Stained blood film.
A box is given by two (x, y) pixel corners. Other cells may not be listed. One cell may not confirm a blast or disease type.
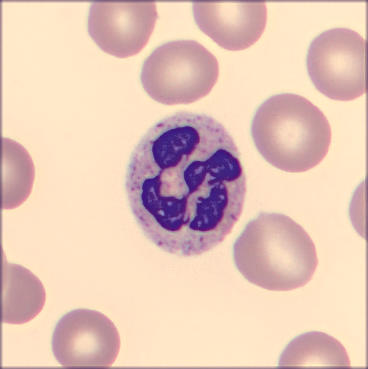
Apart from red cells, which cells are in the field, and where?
Neutrophil: (123, 108)-(247, 257)